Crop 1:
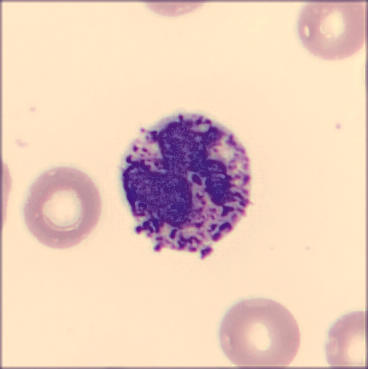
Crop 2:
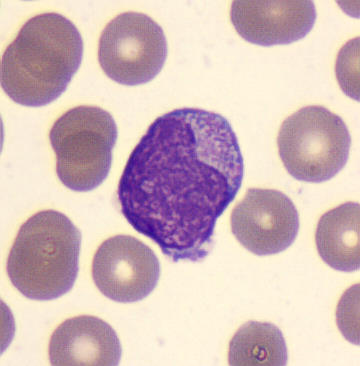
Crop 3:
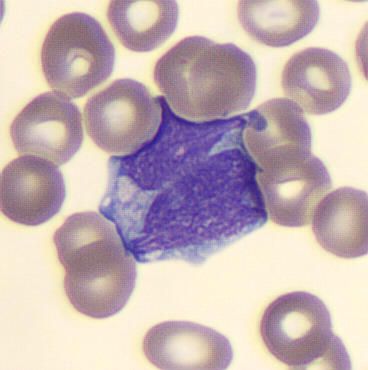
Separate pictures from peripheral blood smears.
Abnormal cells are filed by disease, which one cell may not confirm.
Crop 1: basophil
Crop 2: monocyte
Crop 3: myeloblast